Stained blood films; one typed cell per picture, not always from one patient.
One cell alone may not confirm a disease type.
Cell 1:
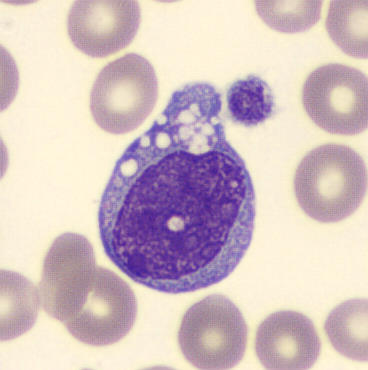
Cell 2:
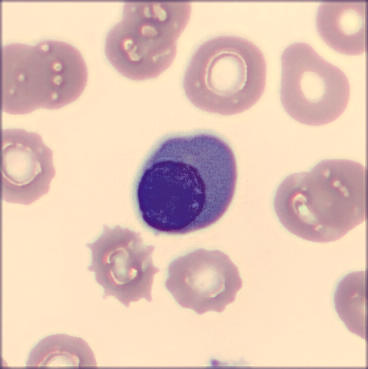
Cell 1: monocyte
Cell 2: erythroblast